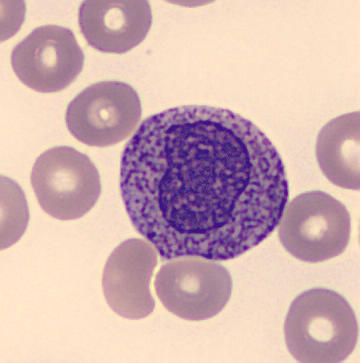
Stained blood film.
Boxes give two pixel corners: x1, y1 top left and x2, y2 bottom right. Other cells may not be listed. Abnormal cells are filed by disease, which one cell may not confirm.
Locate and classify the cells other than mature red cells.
Myelocyte: x1=118 y1=101 x2=289 y2=263